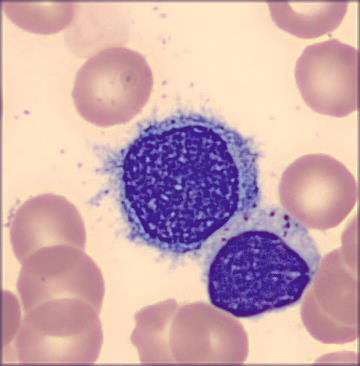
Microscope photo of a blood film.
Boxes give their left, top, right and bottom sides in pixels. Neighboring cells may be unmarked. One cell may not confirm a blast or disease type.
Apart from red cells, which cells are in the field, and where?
Marginal zone lymphoma cell: left=105, top=108, right=261, bottom=258
Marginal zone lymphoma cell: left=203, top=207, right=316, bottom=320